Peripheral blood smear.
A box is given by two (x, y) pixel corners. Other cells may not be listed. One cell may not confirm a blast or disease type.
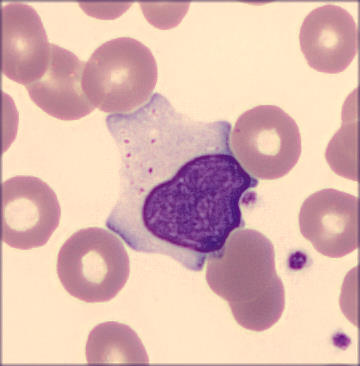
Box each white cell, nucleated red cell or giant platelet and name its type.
Large granular lymphocyte: (102, 92)-(254, 275)